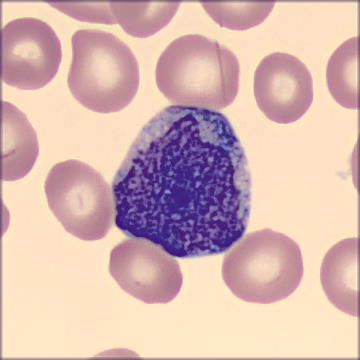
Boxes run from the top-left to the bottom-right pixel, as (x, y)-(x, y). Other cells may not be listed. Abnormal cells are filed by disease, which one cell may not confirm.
Stained blood film.
Undifferentiated blast: (110, 104)-(253, 259)